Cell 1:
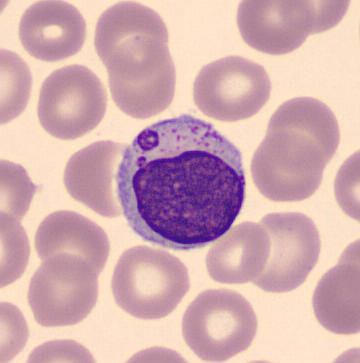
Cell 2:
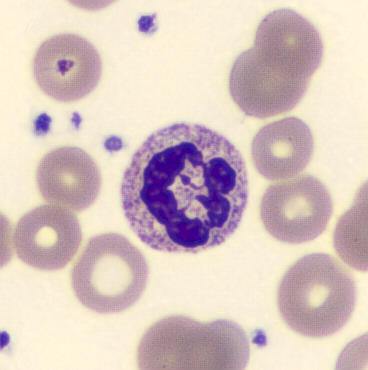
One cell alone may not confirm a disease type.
Separate pictures from peripheral blood smears.
Cell 1: large granular lymphocyte
Cell 2: neutrophil